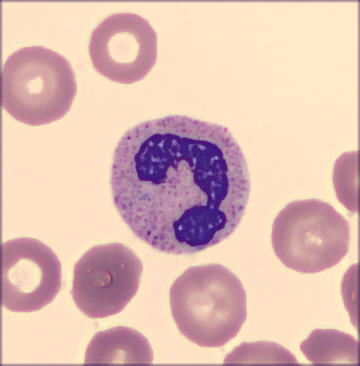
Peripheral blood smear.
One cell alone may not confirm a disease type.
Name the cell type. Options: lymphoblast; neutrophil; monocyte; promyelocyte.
This is a neutrophil.